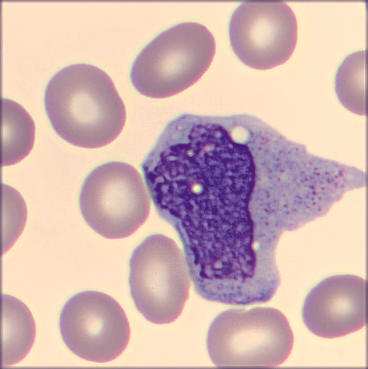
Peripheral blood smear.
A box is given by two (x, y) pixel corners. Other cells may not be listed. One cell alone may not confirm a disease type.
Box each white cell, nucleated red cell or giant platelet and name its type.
Monocyte: (140, 111)-(353, 304)